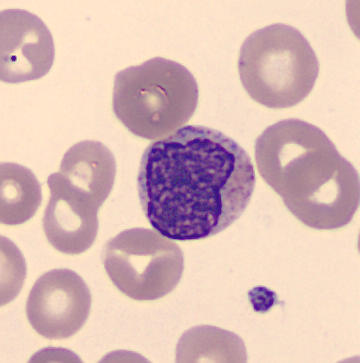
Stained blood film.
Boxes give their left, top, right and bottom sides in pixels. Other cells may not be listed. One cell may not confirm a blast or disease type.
Myelocyte: left=138, top=122, right=253, bottom=243